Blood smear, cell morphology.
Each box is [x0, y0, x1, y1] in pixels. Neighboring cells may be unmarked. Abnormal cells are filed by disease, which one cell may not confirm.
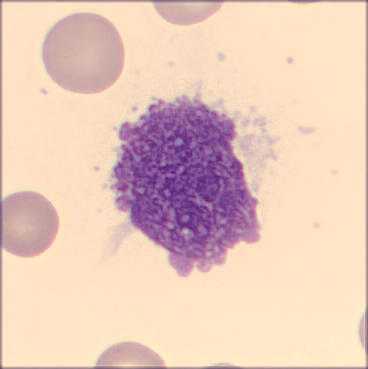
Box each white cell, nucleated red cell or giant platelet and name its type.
Lysed cell: [107, 96, 261, 276]